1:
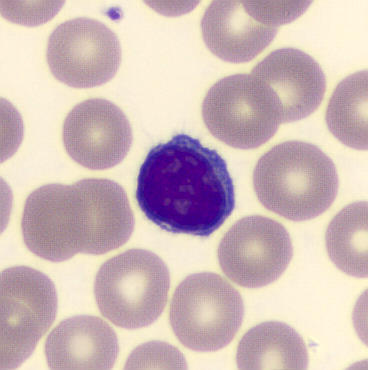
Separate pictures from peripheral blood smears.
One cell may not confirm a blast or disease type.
Lymphocyte.
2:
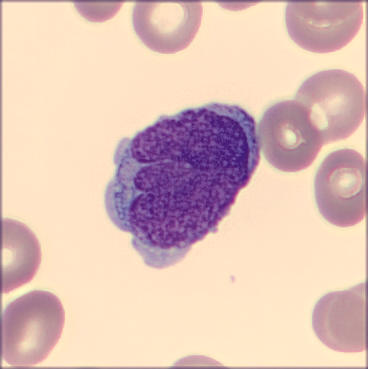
Acute promyelocytic leukemia (AML-M3) cell.
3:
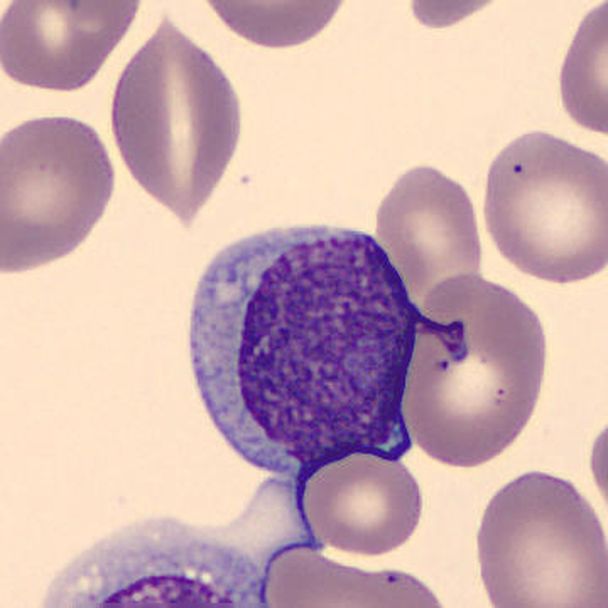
Myeloblast.